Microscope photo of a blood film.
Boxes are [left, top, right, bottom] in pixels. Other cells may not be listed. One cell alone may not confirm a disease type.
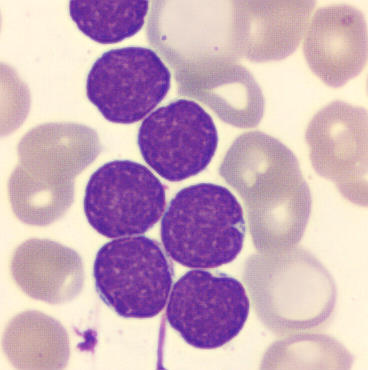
6 cells are marked: follicular lymphoma cell (6).
[76, 147, 163, 224]: follicular lymphoma cell
[78, 229, 155, 313]: follicular lymphoma cell
[83, 44, 170, 123]: follicular lymphoma cell
[136, 99, 218, 182]: follicular lymphoma cell
[145, 186, 278, 285]: follicular lymphoma cell
[167, 265, 248, 349]: follicular lymphoma cell